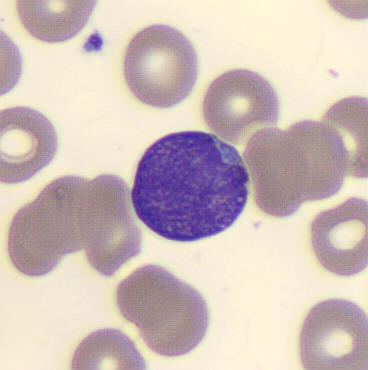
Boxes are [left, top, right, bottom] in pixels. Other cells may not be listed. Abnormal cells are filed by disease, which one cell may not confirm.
Microscope photo of a blood film.
[128, 126, 252, 245]: undifferentiated blast